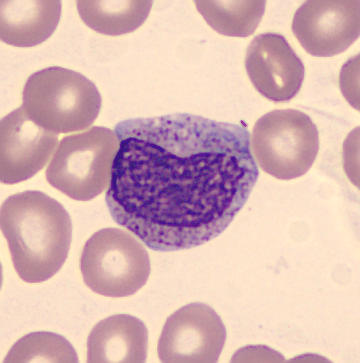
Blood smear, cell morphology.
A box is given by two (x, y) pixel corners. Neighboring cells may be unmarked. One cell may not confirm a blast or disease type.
(104, 107)-(260, 253): metamyelocyte